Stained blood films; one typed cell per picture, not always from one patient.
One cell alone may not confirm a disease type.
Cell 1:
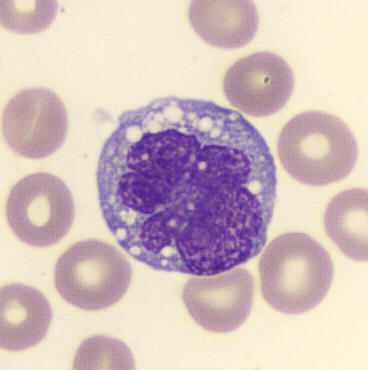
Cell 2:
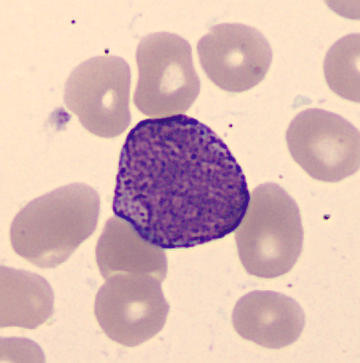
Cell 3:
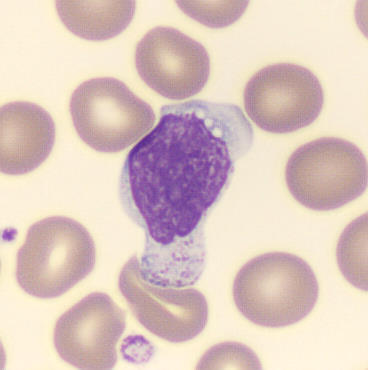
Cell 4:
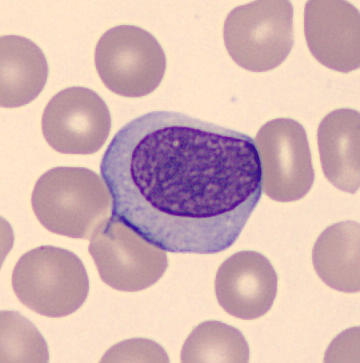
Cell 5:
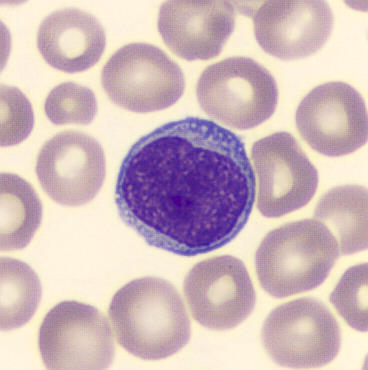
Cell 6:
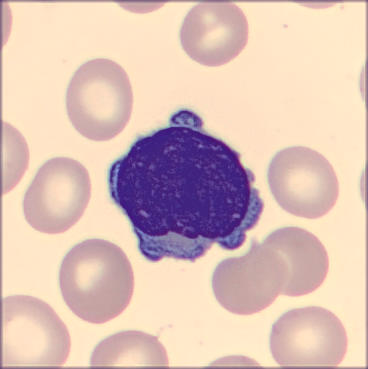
Cell 1: monocyte
Cell 2: promyelocyte
Cell 3: large granular lymphocyte
Cell 4: hyperbasophilic/activated lymphocyte
Cell 5: marginal zone lymphoma cell
Cell 6: Sézary cell